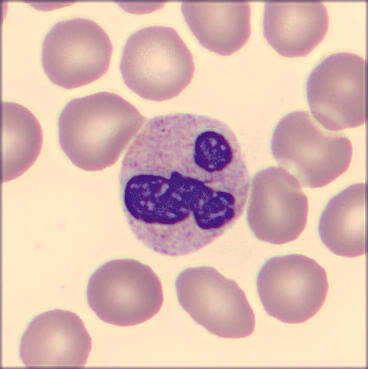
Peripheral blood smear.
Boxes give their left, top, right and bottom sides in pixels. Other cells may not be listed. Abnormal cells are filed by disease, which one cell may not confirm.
left=118, top=112, right=252, bottom=259: neutrophil